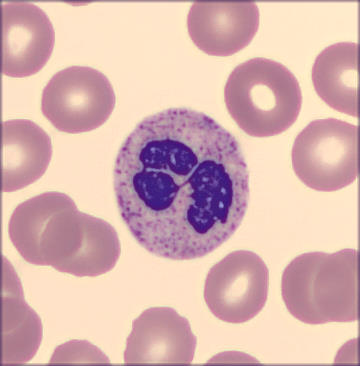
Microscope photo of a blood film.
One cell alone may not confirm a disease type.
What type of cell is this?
This is a neutrophil.